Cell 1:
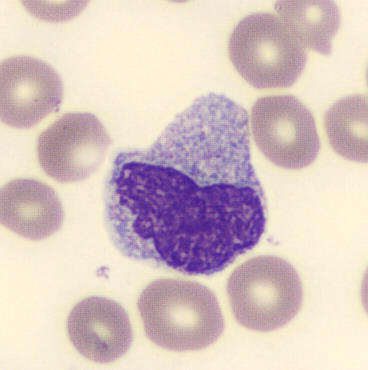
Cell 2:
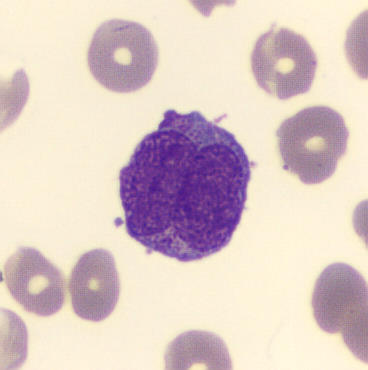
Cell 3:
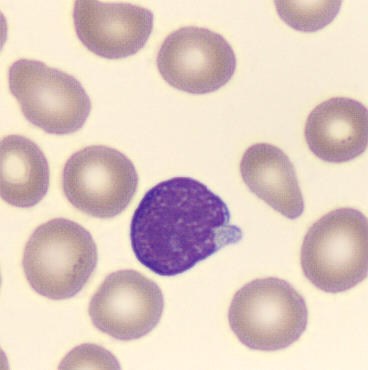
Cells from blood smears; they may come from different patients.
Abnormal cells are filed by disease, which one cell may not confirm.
Cell 1: monocyte
Cell 2: acute promyelocytic leukemia (AML-M3) cell
Cell 3: lymphoblast